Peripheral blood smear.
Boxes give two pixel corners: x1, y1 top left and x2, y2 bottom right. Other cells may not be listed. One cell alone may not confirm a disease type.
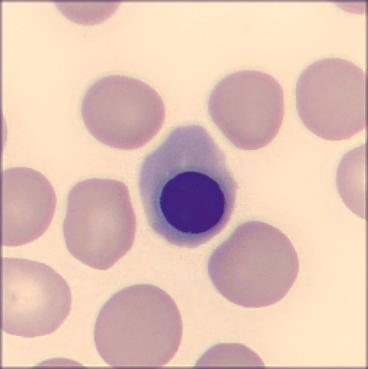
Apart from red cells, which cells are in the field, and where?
Erythroblast: x1=137 y1=123 x2=237 y2=248